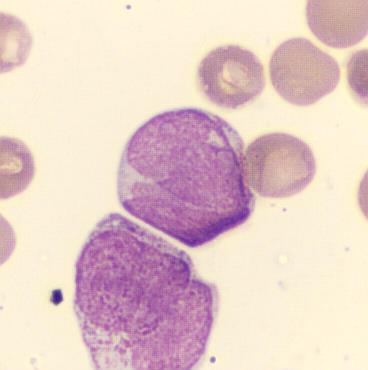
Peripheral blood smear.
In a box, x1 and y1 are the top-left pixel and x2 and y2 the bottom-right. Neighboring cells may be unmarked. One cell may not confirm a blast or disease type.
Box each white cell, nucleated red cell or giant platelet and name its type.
Acute promyelocytic leukemia (AML-M3) cell: x1=54 y1=222 x2=236 y2=370
Acute promyelocytic leukemia (AML-M3) cell: x1=113 y1=103 x2=256 y2=251